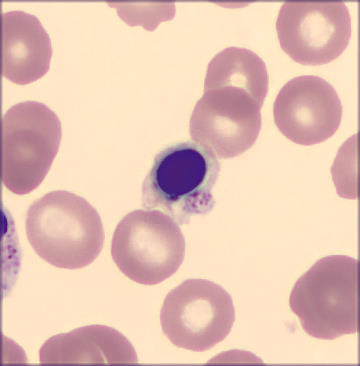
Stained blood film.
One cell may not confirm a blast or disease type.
Erythroblast.